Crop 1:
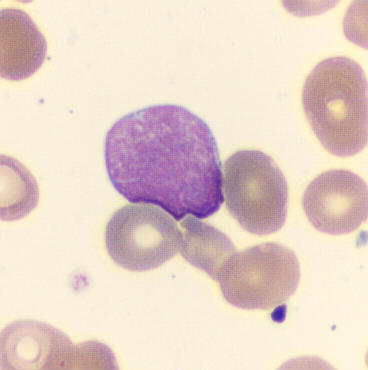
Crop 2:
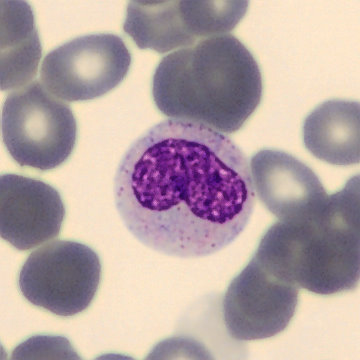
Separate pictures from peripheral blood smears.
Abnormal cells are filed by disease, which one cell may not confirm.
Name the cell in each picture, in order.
Crop 1: lymphoblast
Crop 2: metamyelocyte